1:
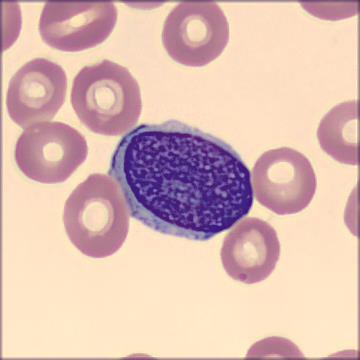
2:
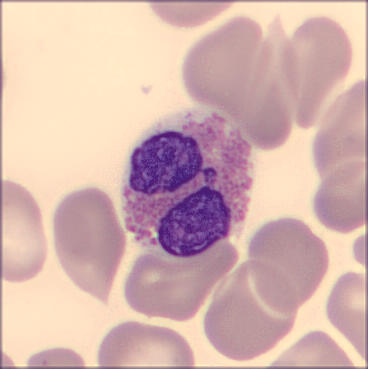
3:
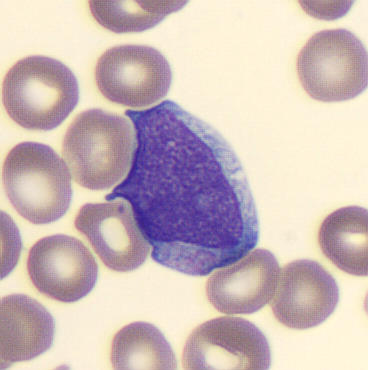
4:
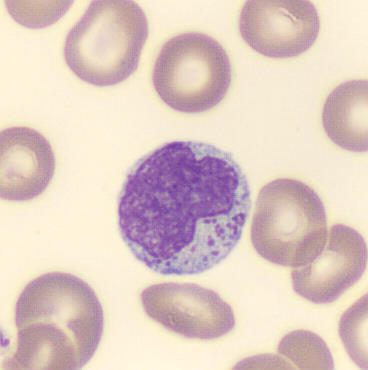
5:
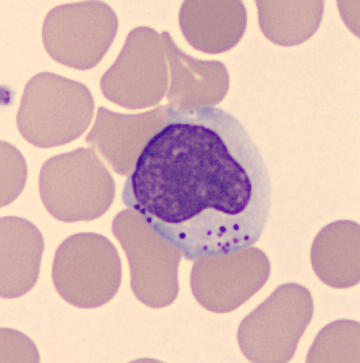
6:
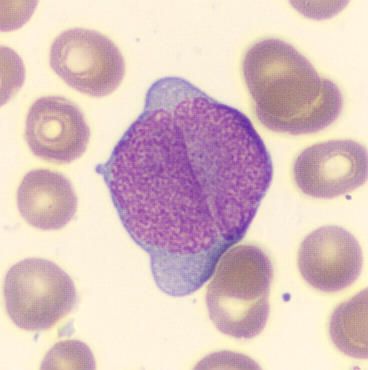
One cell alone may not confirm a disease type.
Stained blood films; one typed cell per picture, not always from one patient.
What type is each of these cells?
1: undifferentiated blast
2: eosinophil
3: myeloblast
4: large granular lymphocyte
5: large granular lymphocyte
6: acute promyelocytic leukemia (AML-M3) cell